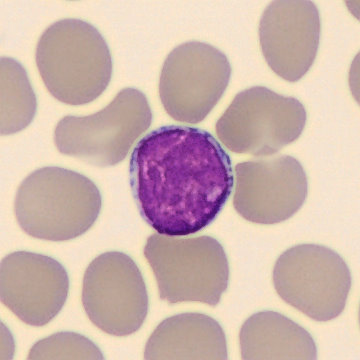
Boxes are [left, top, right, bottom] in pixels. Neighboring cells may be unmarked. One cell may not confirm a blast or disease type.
Microscope photo of a blood film.
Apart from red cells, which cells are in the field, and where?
Chronic lymphocytic leukemia cell: [127, 121, 235, 240]